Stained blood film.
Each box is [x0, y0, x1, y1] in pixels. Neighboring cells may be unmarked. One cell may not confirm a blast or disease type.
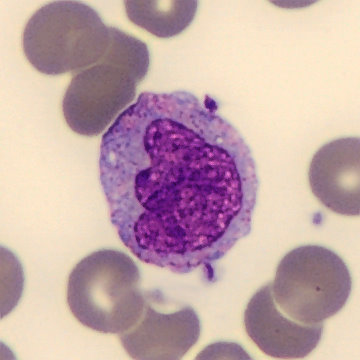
Monocyte: [94, 86, 259, 278]